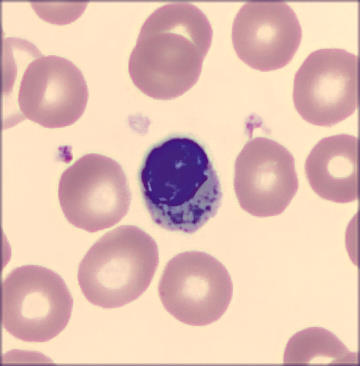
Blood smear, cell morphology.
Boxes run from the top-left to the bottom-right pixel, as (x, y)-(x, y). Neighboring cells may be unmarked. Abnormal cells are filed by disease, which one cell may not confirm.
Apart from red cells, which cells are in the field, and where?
Erythroblast: (138, 133)-(221, 235)